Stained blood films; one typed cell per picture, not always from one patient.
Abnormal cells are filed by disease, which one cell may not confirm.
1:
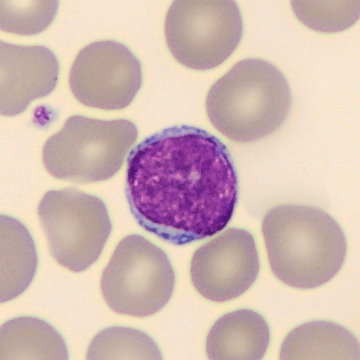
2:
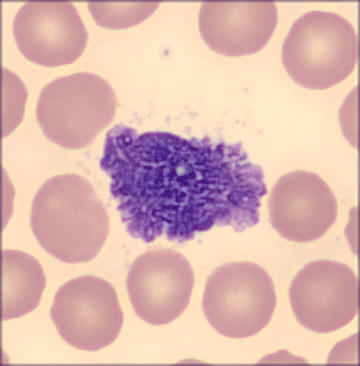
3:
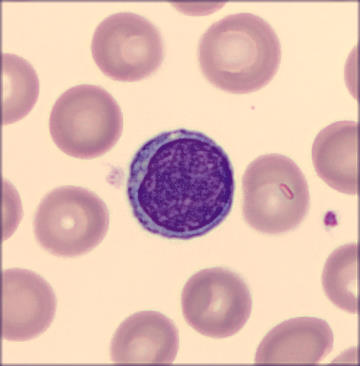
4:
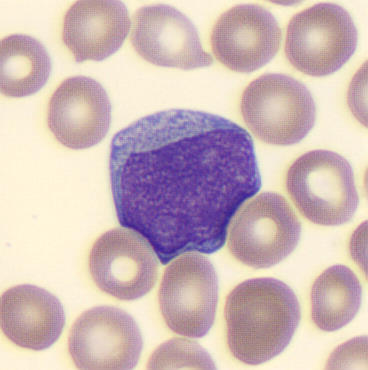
1: chronic lymphocytic leukemia cell
2: lysed cell
3: lymphocyte
4: myeloblast